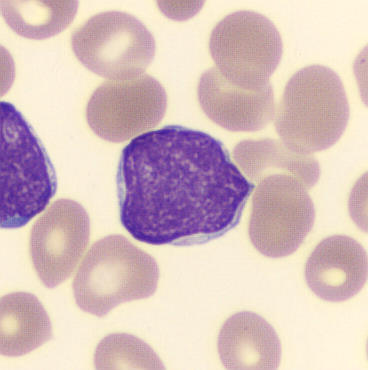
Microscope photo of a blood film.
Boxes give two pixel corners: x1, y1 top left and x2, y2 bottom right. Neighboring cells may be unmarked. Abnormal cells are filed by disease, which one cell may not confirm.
Mantle cell lymphoma cell: x1=113 y1=122 x2=251 y2=250